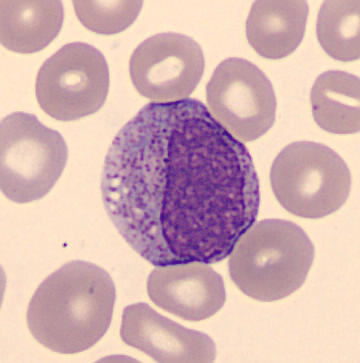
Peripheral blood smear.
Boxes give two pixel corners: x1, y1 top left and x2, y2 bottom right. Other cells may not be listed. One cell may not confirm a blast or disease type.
x1=97 y1=96 x2=260 y2=268: promyelocyte